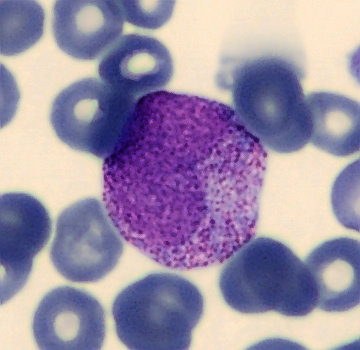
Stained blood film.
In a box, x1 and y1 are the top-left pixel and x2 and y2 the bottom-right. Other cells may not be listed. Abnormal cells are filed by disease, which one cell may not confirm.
Promyelocyte: x1=98 y1=90 x2=267 y2=271